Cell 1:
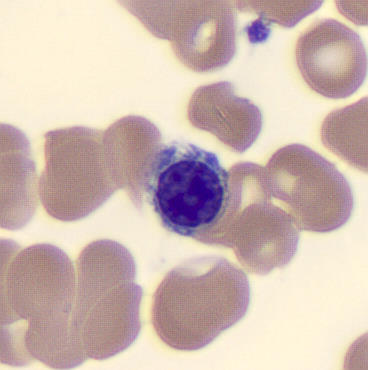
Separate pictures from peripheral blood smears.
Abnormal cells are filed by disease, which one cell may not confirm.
Erythroblast.
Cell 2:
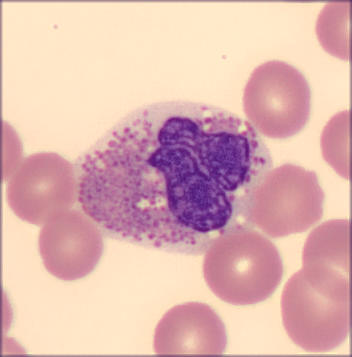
Eosinophil.
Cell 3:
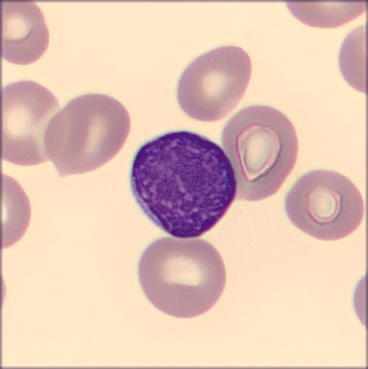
Lymphoblast.